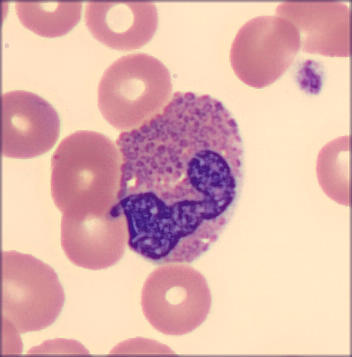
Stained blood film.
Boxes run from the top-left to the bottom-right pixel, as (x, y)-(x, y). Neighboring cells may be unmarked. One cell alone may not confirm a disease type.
(115, 90)-(248, 267): eosinophil